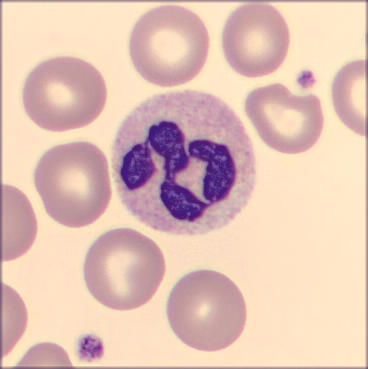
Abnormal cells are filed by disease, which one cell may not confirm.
Stained blood film.
Classified as a neutrophil.